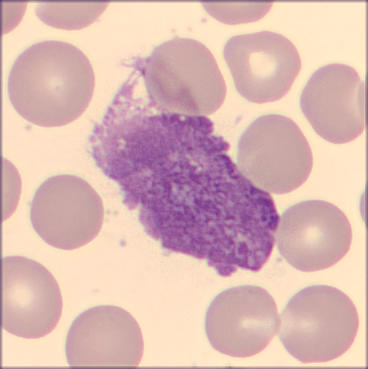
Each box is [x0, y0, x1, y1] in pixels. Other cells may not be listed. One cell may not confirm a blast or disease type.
Blood smear, cell morphology.
Lysed cell: [87, 64, 272, 276]